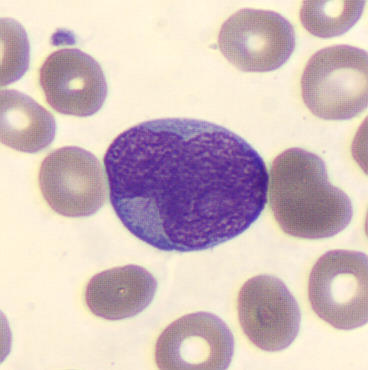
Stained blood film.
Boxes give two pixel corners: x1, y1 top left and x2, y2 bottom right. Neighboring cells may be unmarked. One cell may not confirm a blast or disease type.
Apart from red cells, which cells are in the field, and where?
Myeloblast: x1=99 y1=113 x2=273 y2=257